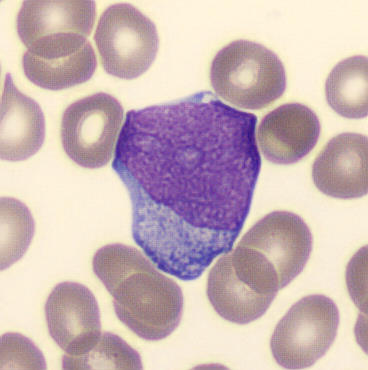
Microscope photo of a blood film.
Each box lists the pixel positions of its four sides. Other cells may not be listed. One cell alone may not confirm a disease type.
Myeloblast: left=112, top=88, right=263, bottom=284